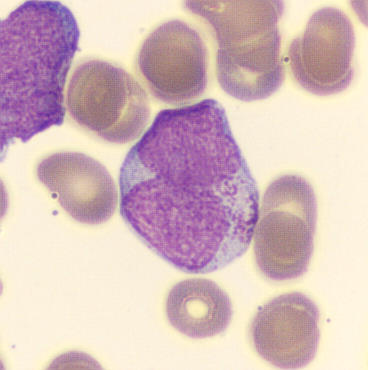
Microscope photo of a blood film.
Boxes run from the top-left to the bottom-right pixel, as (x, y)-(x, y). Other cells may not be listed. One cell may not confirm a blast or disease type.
Acute promyelocytic leukemia (AML-M3) cell: (114, 98)-(263, 277)